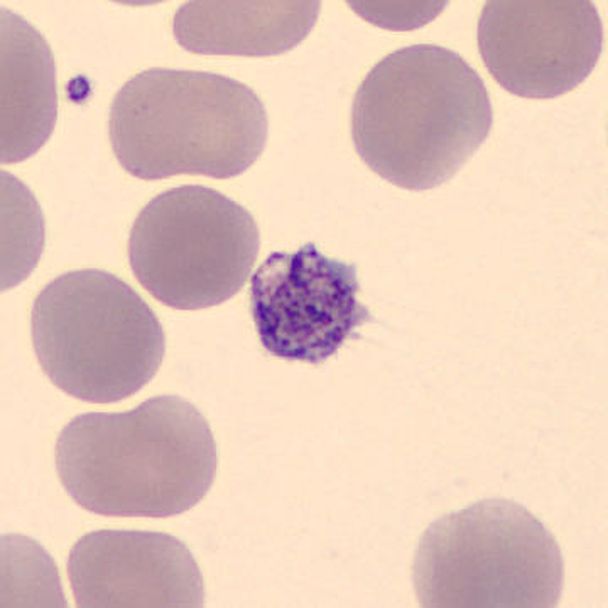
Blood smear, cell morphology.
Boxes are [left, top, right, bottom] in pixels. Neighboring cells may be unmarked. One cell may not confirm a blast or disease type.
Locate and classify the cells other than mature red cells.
Giant platelet: [250, 242, 367, 366]